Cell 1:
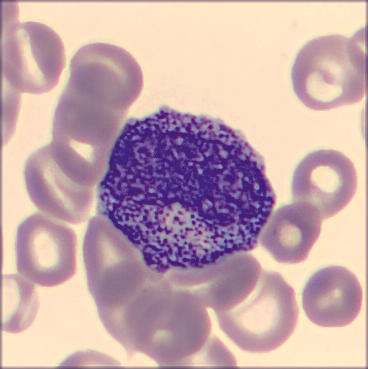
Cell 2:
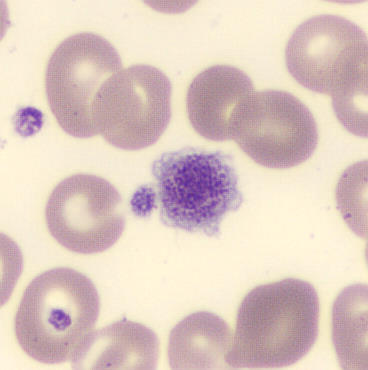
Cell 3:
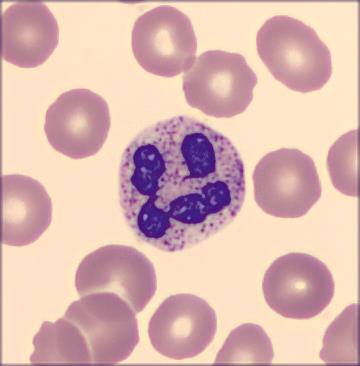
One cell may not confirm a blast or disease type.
Separate pictures from peripheral blood smears.
Cell 1: myelocyte
Cell 2: giant platelet
Cell 3: neutrophil